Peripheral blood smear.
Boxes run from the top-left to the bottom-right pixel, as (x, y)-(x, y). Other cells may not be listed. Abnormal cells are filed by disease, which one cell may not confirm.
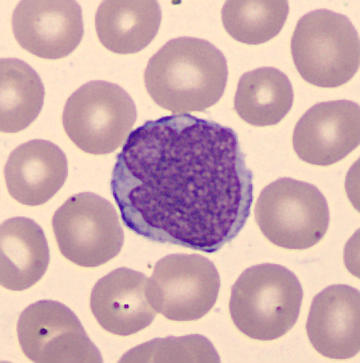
Mantle cell lymphoma cell: (108, 110)-(254, 254)